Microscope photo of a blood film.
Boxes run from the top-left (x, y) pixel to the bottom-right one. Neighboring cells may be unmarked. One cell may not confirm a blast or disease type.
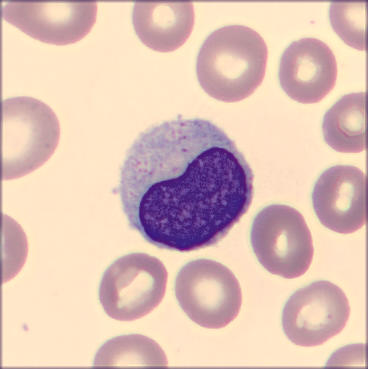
Large granular lymphocyte: (118, 117) to (255, 253)